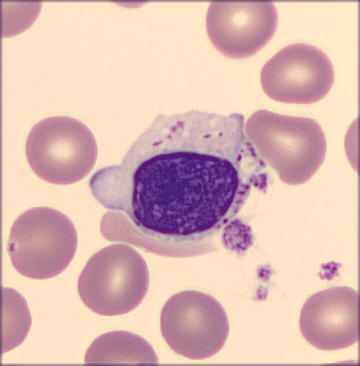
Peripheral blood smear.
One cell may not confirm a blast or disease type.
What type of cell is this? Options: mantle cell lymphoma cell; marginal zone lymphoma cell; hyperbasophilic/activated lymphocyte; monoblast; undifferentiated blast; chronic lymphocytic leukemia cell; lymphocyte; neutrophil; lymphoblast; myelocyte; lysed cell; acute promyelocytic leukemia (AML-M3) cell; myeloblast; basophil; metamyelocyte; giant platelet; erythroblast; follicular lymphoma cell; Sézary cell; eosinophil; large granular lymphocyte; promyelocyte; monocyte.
This is a large granular lymphocyte.